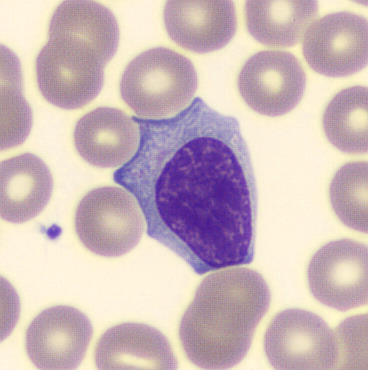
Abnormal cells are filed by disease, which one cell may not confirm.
Blood smear, cell morphology.
The cell is a hyperbasophilic/activated lymphocyte.